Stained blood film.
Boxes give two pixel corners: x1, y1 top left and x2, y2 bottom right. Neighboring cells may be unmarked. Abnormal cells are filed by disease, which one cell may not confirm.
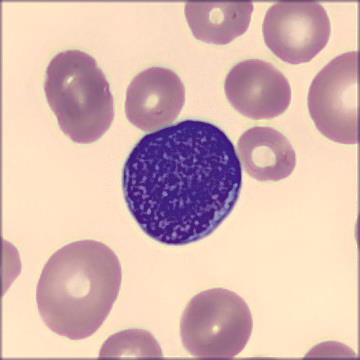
x1=120 y1=117 x2=244 y2=247: undifferentiated blast